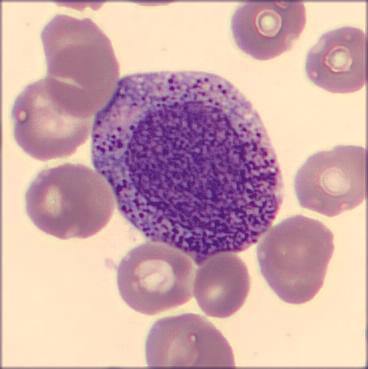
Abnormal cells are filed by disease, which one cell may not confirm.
Stained blood film.
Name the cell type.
This is a myelocyte.